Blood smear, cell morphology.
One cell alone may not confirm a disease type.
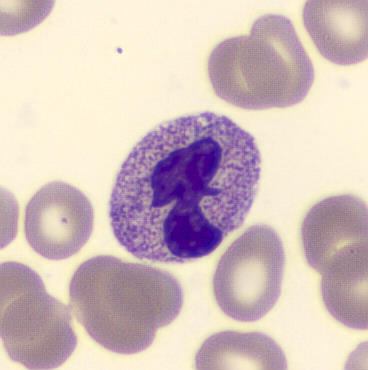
Cell type: neutrophil.